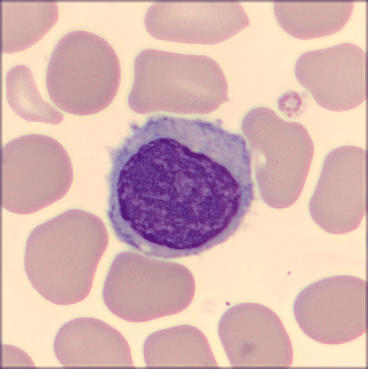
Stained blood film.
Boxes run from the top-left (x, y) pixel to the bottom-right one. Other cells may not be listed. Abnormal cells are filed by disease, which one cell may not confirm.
Marginal zone lymphoma cell: (105, 113) to (256, 262)